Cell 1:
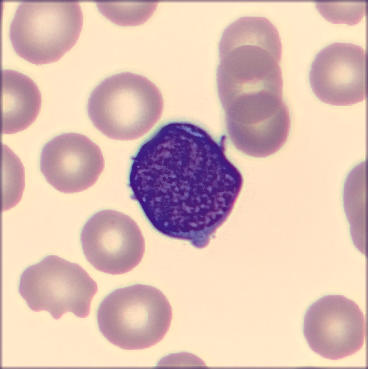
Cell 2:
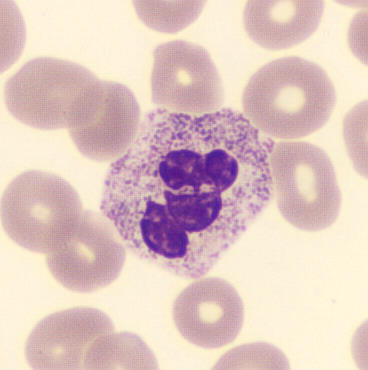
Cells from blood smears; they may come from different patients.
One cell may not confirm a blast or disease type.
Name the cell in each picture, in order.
Cell 1: lymphoblast
Cell 2: neutrophil